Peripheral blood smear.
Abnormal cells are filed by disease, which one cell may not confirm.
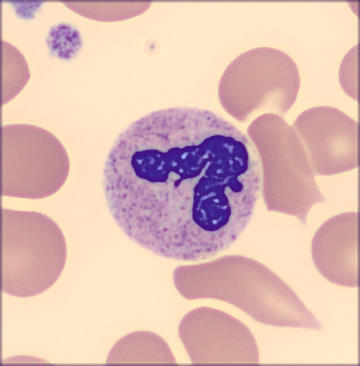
This is a neutrophil.